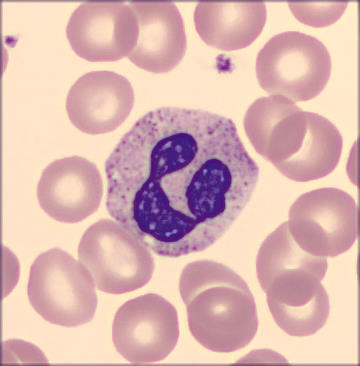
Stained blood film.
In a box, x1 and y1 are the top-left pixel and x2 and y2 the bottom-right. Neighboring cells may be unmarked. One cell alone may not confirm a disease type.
Neutrophil: x1=103 y1=103 x2=258 y2=257